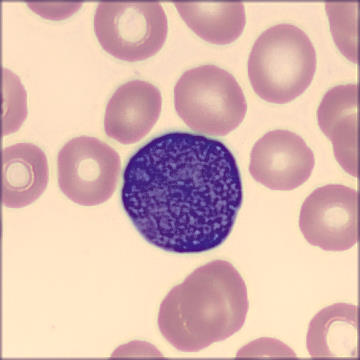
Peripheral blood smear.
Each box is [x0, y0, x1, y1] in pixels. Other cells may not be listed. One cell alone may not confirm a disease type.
[120, 128, 245, 255]: undifferentiated blast